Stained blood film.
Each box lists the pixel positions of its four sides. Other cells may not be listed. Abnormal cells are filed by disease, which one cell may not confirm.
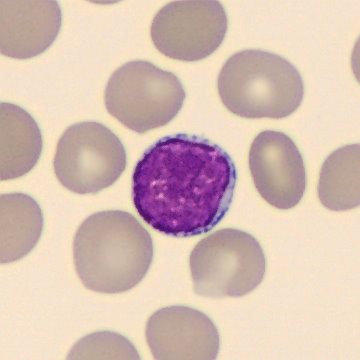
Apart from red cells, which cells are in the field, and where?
Chronic lymphocytic leukemia cell: left=130, top=130, right=239, bottom=239